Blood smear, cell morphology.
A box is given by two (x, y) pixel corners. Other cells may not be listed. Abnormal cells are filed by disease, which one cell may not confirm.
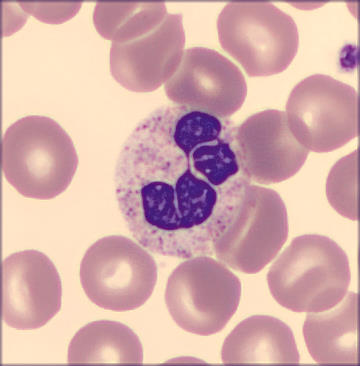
Neutrophil: (113, 102)-(244, 260)